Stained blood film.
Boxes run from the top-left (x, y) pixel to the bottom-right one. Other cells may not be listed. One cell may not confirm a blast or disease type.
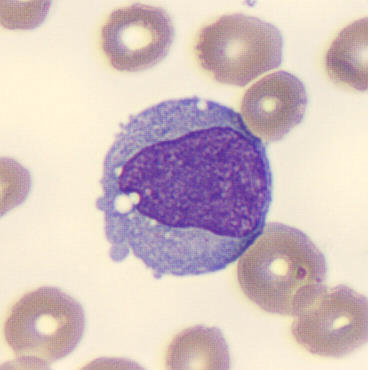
(95, 93) to (277, 281): monoblast